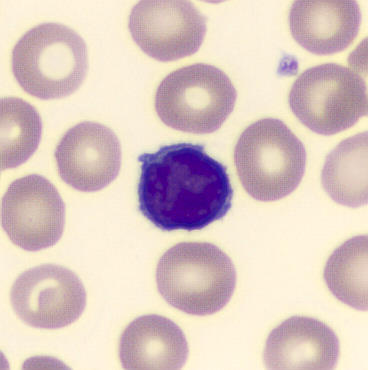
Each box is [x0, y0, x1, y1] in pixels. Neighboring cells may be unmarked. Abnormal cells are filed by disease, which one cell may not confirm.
Microscope photo of a blood film.
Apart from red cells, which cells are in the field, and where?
Marginal zone lymphoma cell: [133, 137, 236, 235]